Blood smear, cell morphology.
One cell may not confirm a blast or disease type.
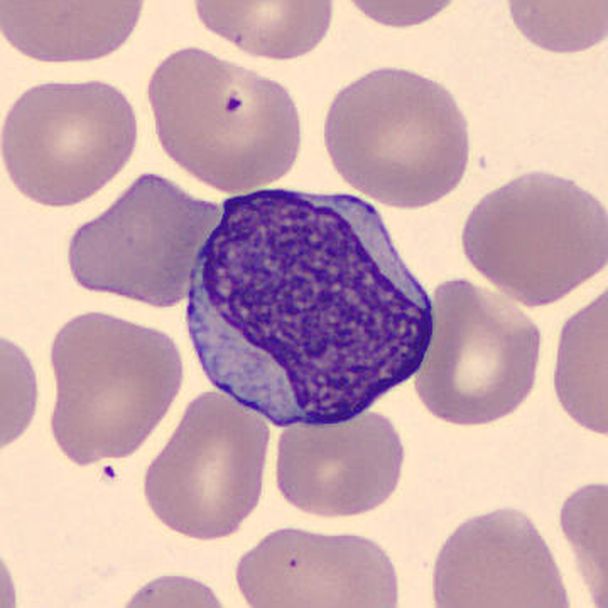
The cell is a lymphocyte.